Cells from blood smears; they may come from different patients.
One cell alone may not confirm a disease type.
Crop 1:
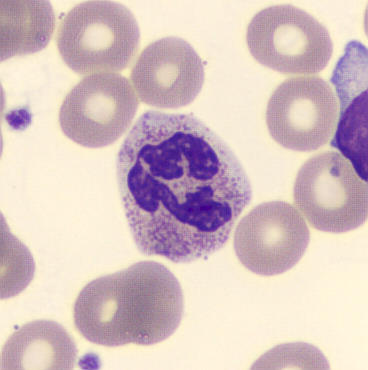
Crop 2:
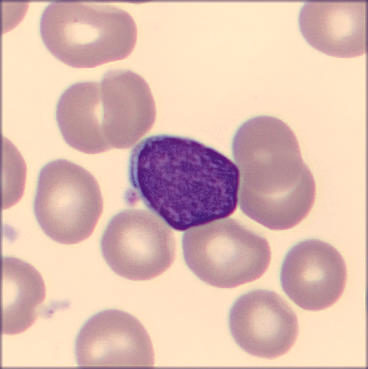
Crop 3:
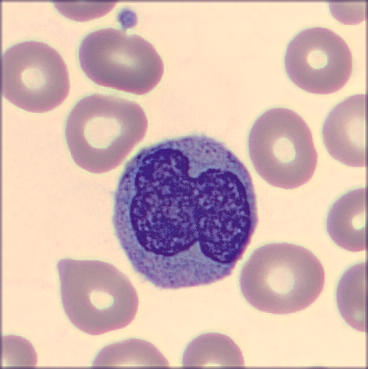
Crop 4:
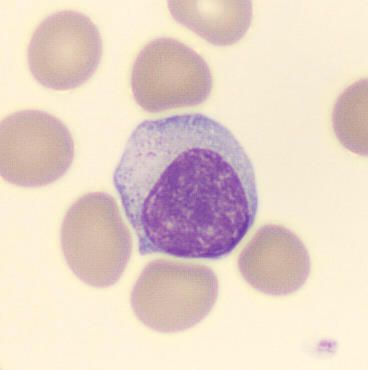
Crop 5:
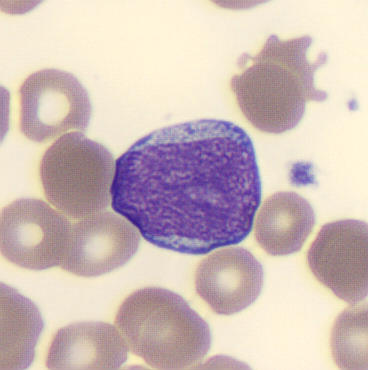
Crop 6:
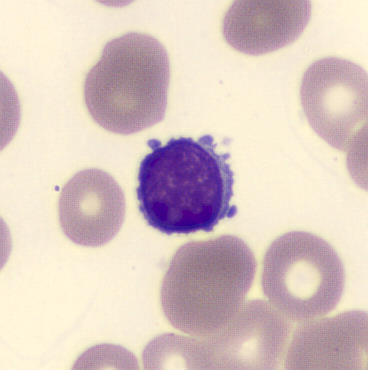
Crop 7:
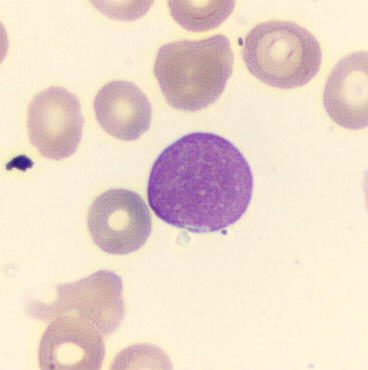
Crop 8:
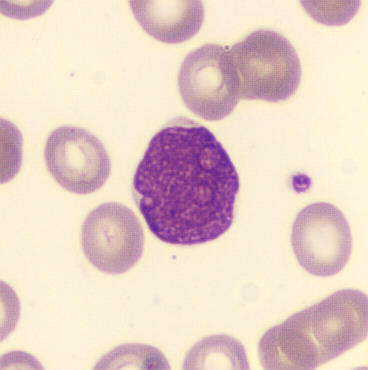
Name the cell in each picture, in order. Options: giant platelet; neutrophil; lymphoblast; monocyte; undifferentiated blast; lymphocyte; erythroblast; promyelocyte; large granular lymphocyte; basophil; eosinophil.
Crop 1: neutrophil
Crop 2: lymphoblast
Crop 3: monocyte
Crop 4: large granular lymphocyte
Crop 5: undifferentiated blast
Crop 6: lymphocyte
Crop 7: lymphoblast
Crop 8: lymphoblast